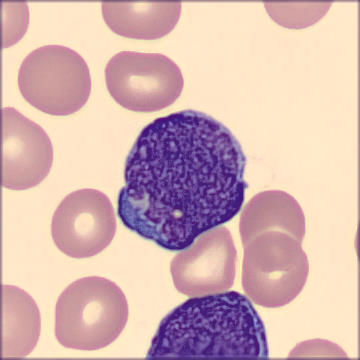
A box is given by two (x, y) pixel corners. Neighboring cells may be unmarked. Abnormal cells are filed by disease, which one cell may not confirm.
Microscope photo of a blood film.
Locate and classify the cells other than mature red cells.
Undifferentiated blast: (106, 265)-(267, 360)
Undifferentiated blast: (117, 107)-(249, 254)